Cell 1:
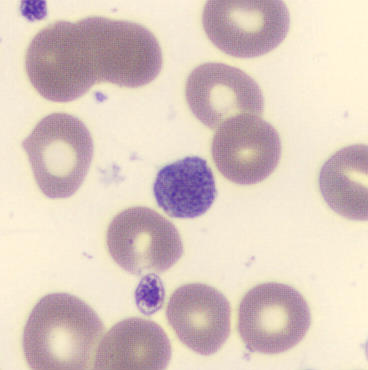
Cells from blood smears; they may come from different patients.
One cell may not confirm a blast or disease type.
Giant platelet.
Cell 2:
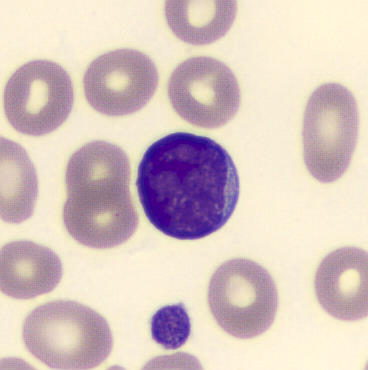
Lymphocyte.
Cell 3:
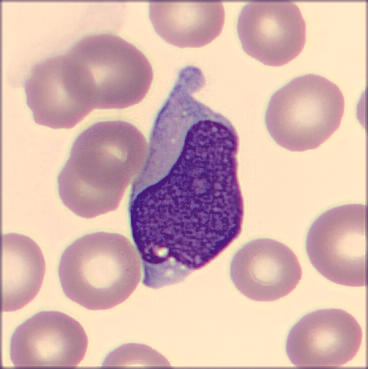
Myeloblast.